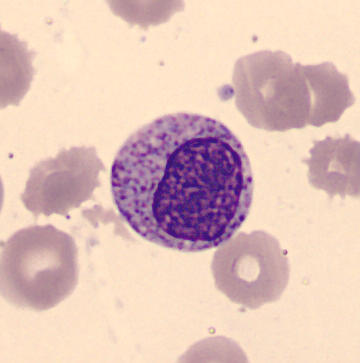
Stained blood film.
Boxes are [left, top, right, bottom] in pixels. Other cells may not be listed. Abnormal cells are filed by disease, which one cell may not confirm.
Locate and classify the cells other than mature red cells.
Myelocyte: [108, 110, 256, 256]